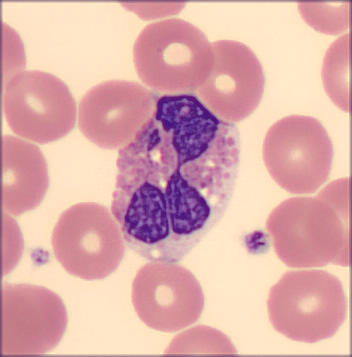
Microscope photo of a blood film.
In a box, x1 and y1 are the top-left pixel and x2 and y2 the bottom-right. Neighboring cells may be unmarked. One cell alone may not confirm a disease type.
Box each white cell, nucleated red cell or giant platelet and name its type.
Eosinophil: x1=111 y1=90 x2=241 y2=263